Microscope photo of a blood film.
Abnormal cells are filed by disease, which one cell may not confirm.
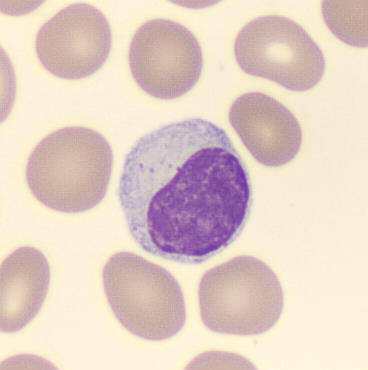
Large granular lymphocyte.